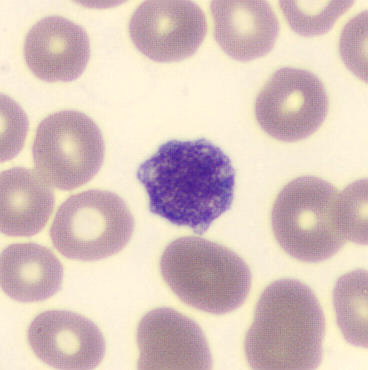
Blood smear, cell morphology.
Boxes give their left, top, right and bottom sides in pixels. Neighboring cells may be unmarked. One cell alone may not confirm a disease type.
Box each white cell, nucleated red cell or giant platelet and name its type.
Giant platelet: left=136, top=133, right=239, bottom=232